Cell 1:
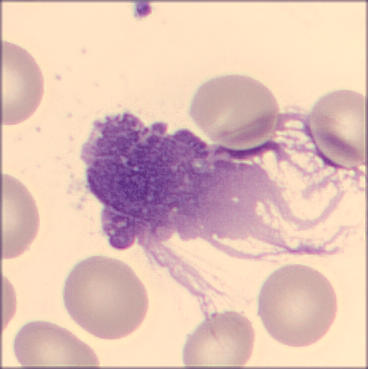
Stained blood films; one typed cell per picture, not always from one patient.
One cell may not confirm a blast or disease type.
Lysed cell.
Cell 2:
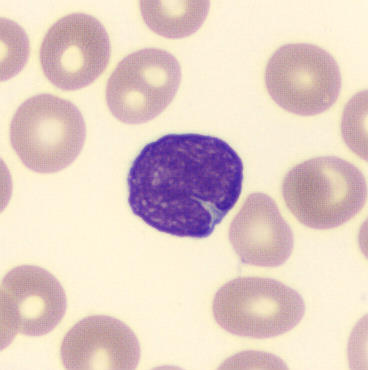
Mantle cell lymphoma cell.